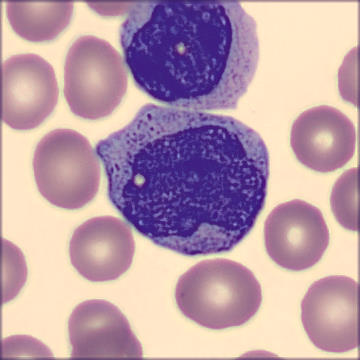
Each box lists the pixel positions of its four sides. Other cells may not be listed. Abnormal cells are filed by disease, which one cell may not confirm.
Blood smear, cell morphology.
Acute promyelocytic leukemia (AML-M3) cell: left=98, top=99, right=272, bottom=258